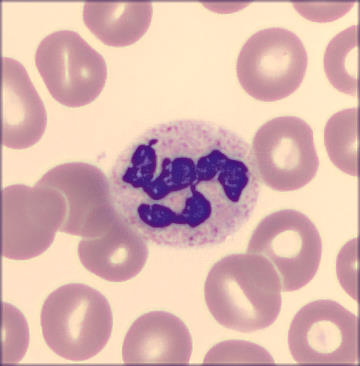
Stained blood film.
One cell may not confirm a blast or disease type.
Neutrophil.